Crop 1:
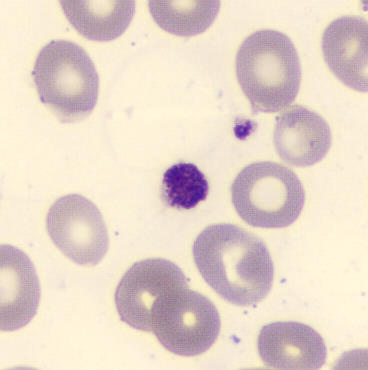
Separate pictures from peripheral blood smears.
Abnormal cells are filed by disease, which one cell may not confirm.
Giant platelet.
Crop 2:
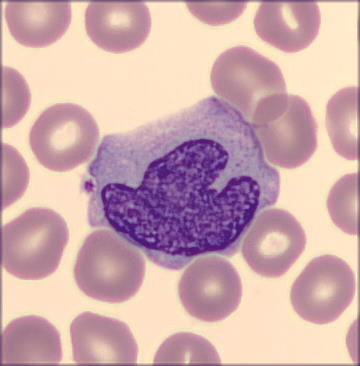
Monocyte.
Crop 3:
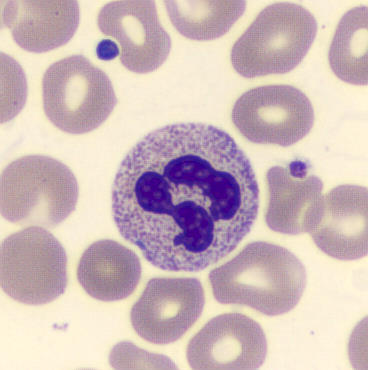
Neutrophil.
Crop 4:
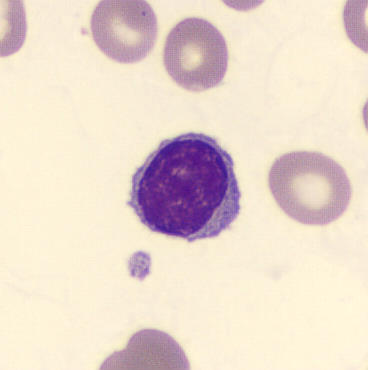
Lymphocyte.
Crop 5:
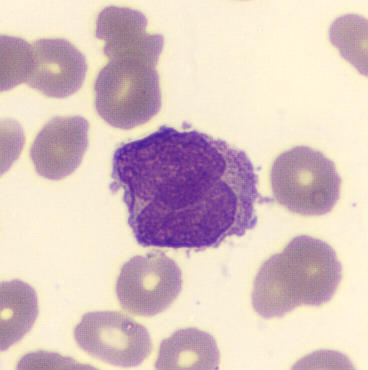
Acute promyelocytic leukemia (AML-M3) cell.
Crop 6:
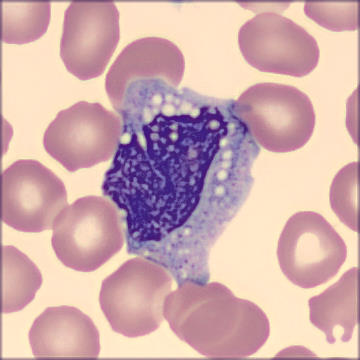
Monocyte.
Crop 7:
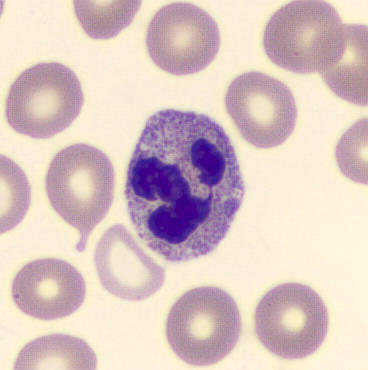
Neutrophil.
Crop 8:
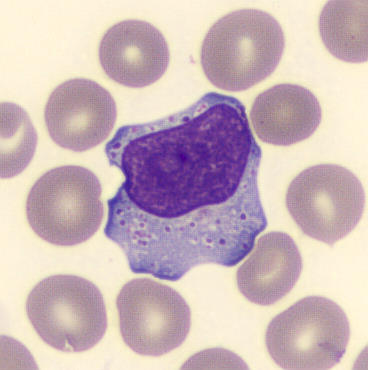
Large granular lymphocyte.